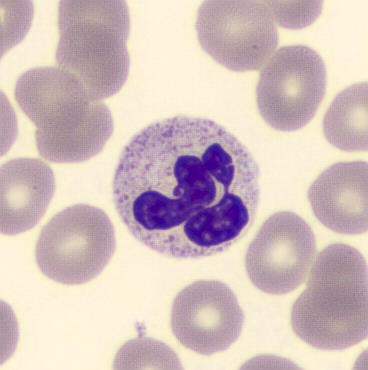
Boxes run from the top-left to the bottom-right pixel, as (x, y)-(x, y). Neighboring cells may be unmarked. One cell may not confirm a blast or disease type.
Peripheral blood smear.
Neutrophil: (111, 113)-(263, 262)